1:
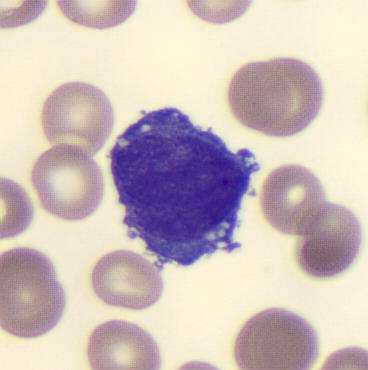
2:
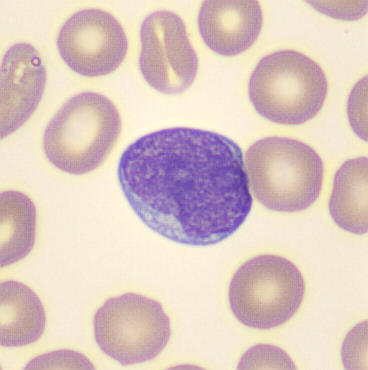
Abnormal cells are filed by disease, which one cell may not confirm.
Separate pictures from peripheral blood smears.
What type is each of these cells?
1: acute promyelocytic leukemia (AML-M3) cell
2: undifferentiated blast